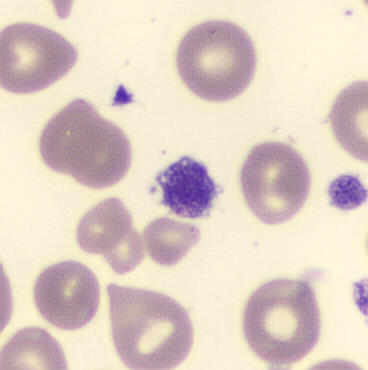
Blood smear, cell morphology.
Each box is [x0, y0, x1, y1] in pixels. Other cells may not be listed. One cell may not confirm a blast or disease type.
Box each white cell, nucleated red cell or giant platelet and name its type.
Giant platelet: [153, 155, 223, 220]